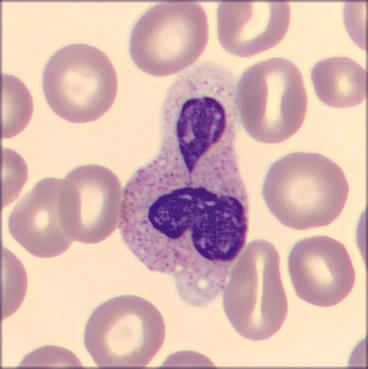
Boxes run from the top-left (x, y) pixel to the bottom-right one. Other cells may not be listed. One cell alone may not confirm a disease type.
Peripheral blood smear.
Neutrophil: (120, 59) to (252, 313)